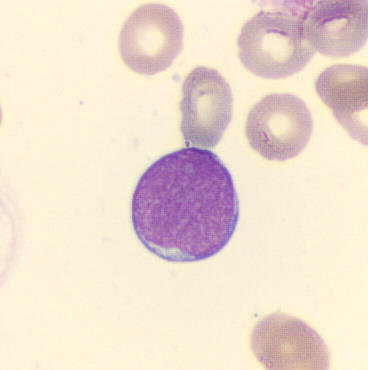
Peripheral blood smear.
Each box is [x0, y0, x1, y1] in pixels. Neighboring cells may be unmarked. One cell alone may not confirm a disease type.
[128, 144, 242, 265]: lymphoblast